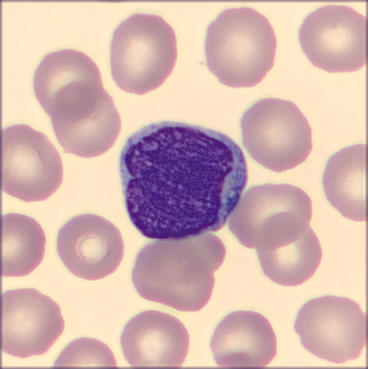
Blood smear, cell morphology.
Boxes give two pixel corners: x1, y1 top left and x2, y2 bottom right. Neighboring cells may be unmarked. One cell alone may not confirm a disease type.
x1=117 y1=117 x2=245 y2=241: lymphoblast